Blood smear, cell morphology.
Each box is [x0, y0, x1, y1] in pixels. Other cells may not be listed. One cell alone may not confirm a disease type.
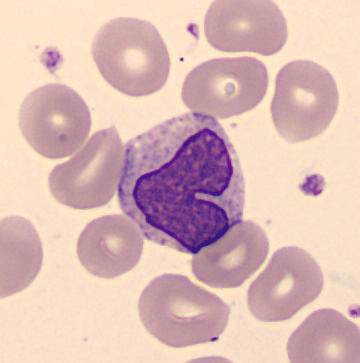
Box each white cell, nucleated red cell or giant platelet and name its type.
Metamyelocyte: [118, 111, 247, 256]